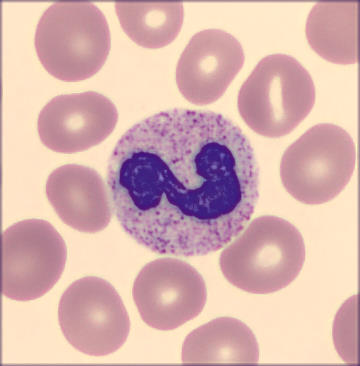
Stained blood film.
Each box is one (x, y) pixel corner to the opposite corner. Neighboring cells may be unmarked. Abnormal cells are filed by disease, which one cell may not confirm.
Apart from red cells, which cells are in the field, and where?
Neutrophil: (106, 105) to (260, 257)